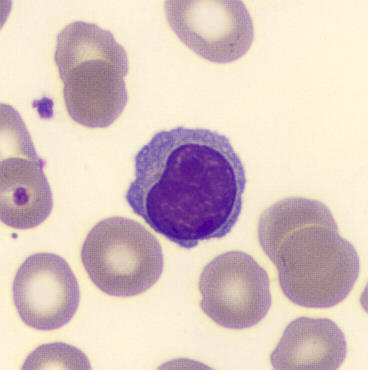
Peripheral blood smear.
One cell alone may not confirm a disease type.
Cell type: lymphocyte.